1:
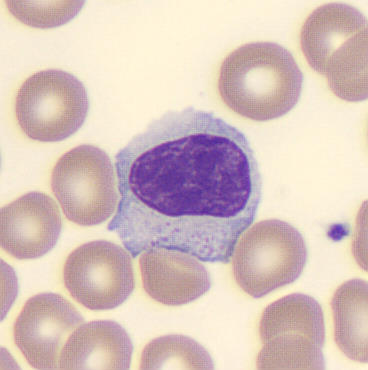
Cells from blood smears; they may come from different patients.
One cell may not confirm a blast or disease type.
Large granular lymphocyte.
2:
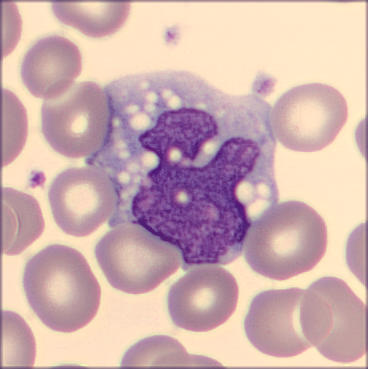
Monocyte.
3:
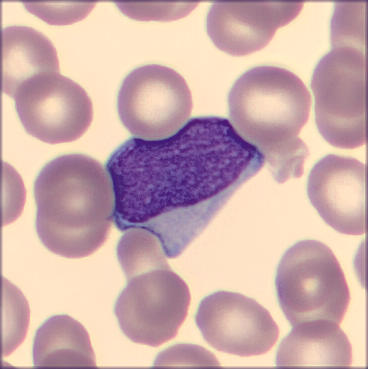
Undifferentiated blast.
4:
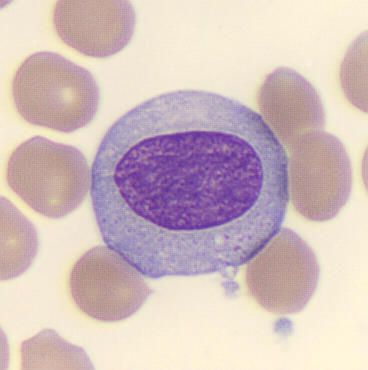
Monoblast.